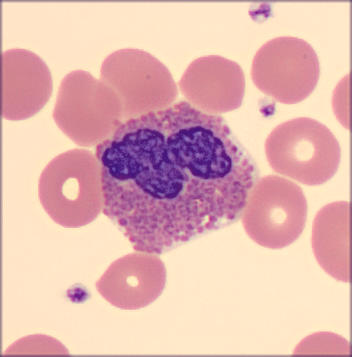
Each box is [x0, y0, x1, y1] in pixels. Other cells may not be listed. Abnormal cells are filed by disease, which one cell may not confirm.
Peripheral blood smear.
Eosinophil: [97, 100, 254, 253]